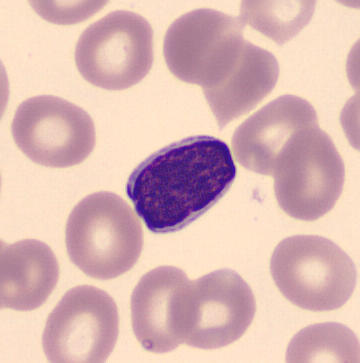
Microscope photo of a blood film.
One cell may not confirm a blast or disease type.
Chronic lymphocytic leukemia cell.